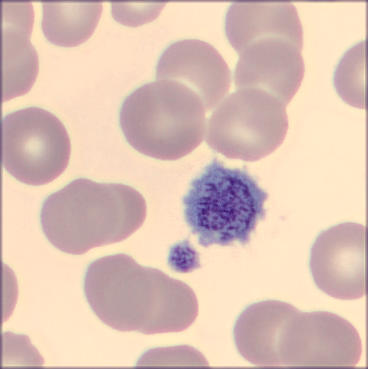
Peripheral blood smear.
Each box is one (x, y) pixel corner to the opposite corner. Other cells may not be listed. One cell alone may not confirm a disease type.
Giant platelet: (179, 160) to (268, 248)